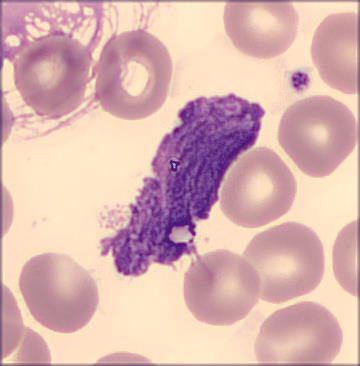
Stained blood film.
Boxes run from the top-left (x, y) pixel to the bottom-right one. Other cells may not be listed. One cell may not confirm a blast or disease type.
Lysed cell: (104, 68) to (270, 267)